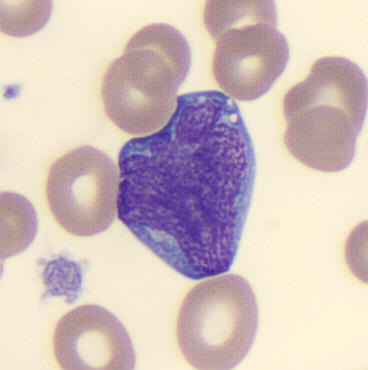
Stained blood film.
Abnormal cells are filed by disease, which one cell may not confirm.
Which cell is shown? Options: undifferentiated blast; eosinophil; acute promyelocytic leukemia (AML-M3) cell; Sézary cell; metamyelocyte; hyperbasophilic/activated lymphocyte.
Undifferentiated blast.